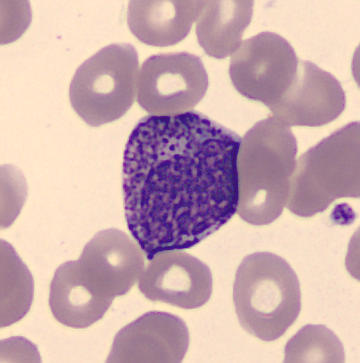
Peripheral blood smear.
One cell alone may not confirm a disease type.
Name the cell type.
The cell is a promyelocyte.